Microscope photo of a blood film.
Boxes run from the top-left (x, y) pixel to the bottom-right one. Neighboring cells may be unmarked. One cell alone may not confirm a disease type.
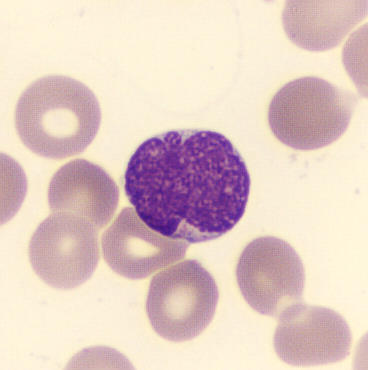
Undifferentiated blast: (123, 123) to (253, 245)